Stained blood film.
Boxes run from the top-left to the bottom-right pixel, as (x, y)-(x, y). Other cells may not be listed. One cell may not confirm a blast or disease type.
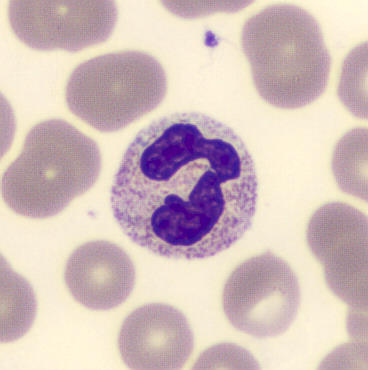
(109, 107)-(260, 260): neutrophil